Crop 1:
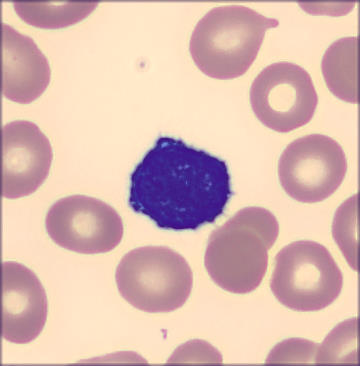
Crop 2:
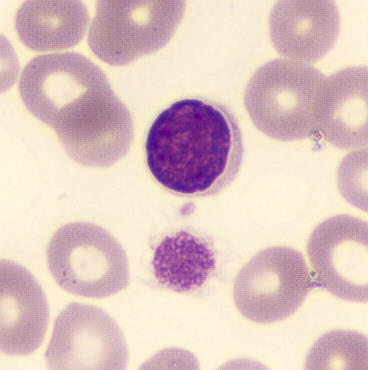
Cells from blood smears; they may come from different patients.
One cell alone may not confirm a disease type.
Crop 1: lymphocyte
Crop 2: lymphocyte